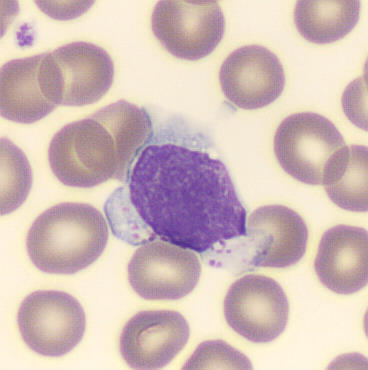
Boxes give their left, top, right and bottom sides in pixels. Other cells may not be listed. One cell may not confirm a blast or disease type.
Blood smear, cell morphology.
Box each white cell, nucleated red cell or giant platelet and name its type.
Large granular lymphocyte: left=106, top=115, right=248, bottom=259